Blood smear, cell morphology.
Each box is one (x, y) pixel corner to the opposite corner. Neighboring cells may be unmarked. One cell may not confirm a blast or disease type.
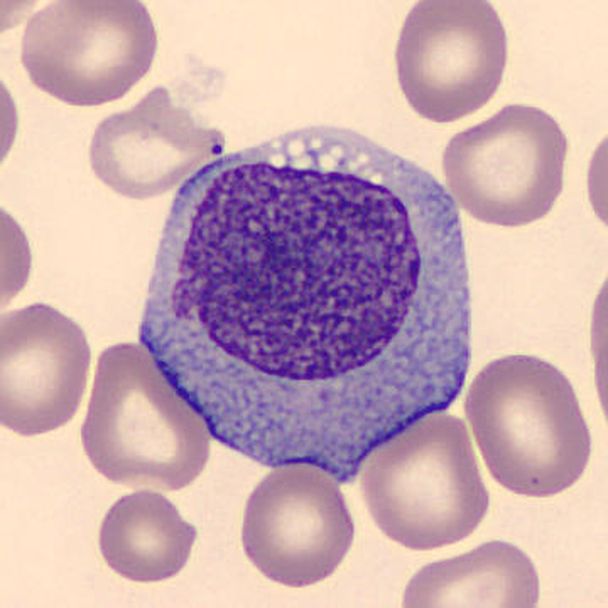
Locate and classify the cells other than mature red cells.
Monoblast: (140, 117) to (468, 478)